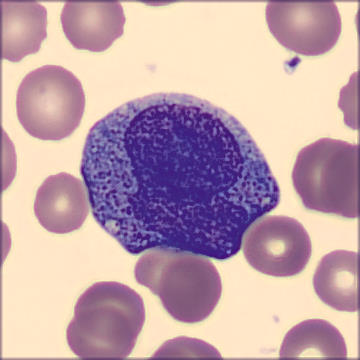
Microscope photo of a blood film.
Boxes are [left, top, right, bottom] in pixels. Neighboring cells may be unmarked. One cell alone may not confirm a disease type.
Acute promyelocytic leukemia (AML-M3) cell: [77, 88, 280, 261]